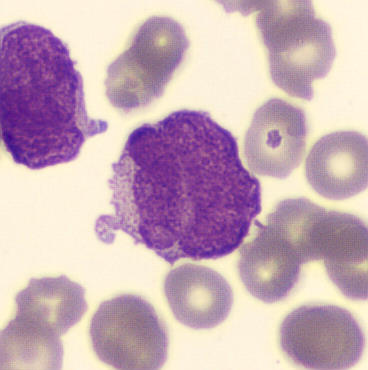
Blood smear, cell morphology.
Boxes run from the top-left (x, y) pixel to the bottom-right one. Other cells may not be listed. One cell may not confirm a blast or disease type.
Acute promyelocytic leukemia (AML-M3) cell: (106, 107) to (263, 264)